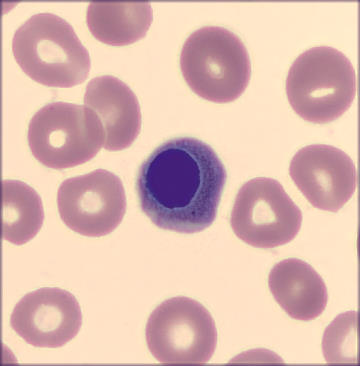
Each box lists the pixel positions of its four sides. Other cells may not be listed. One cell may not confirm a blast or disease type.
Stained blood film.
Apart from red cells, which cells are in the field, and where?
Erythroblast: left=136, top=134, right=226, bottom=235